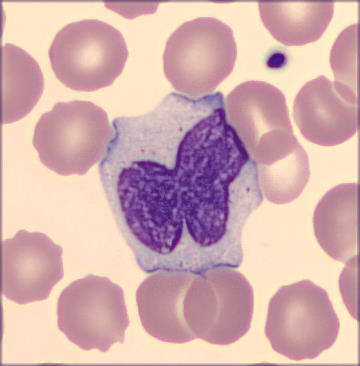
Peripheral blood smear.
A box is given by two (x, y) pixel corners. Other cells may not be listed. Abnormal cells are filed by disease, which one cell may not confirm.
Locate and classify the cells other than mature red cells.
Monocyte: (96, 89)-(262, 277)